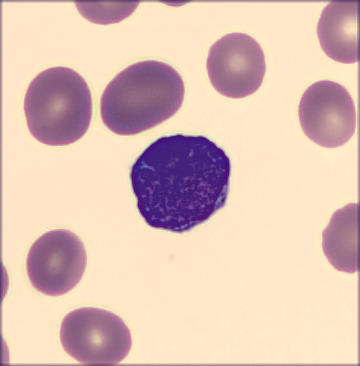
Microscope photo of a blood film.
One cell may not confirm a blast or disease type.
Follicular lymphoma cell.